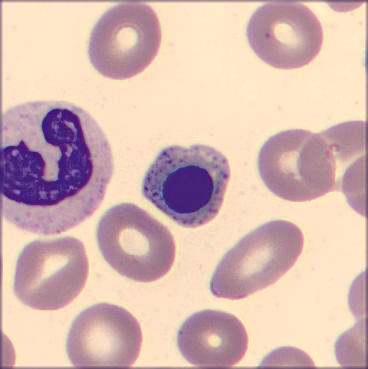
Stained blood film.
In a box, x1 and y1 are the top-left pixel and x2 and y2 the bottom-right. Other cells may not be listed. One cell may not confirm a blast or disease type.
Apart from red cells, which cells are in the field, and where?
Neutrophil: x1=0 y1=98 x2=114 y2=235
Erythroblast: x1=140 y1=143 x2=232 y2=227